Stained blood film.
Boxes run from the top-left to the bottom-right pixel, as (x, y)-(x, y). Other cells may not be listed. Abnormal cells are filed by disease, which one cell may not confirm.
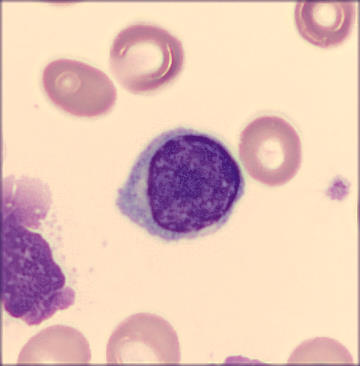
(115, 125)-(244, 243): chronic lymphocytic leukemia cell